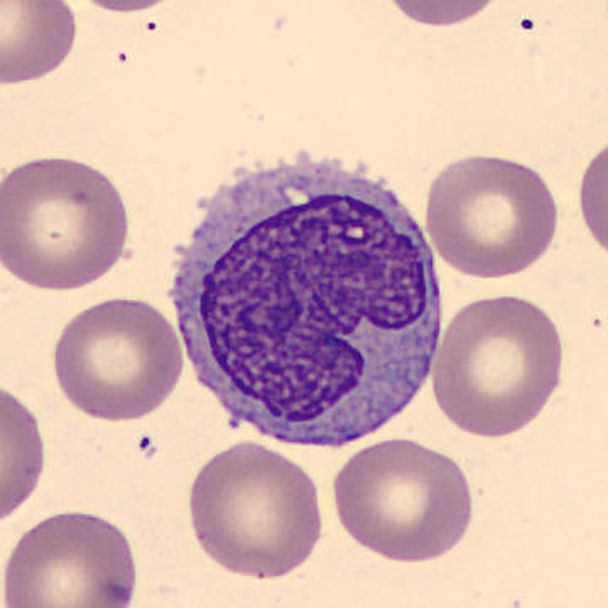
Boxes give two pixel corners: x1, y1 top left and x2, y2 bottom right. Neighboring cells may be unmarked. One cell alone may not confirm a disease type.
Blood smear, cell morphology.
x1=171 y1=151 x2=444 y2=449: monocyte